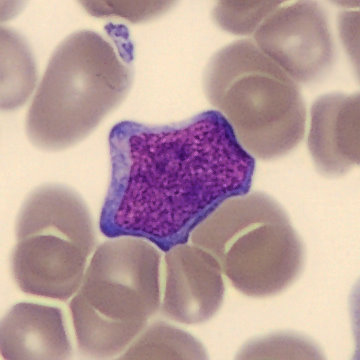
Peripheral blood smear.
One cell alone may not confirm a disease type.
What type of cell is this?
This is an undifferentiated blast.